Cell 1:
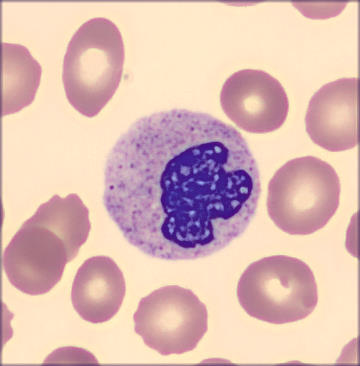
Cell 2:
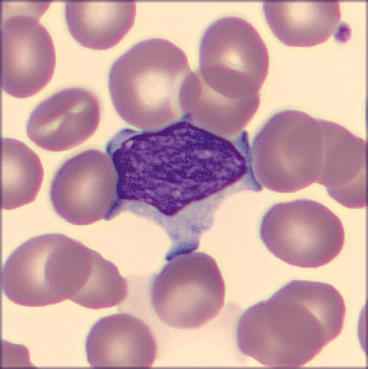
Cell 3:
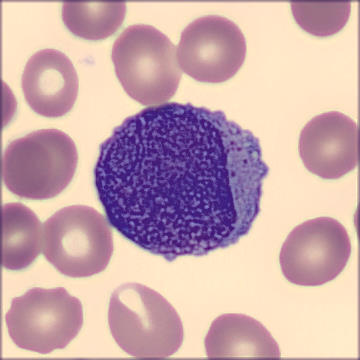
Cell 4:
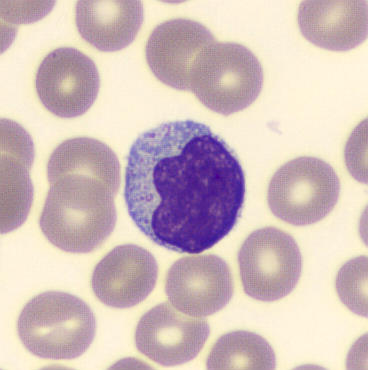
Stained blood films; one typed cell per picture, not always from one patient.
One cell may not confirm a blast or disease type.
Cell 1: neutrophil
Cell 2: hyperbasophilic/activated lymphocyte
Cell 3: acute promyelocytic leukemia (AML-M3) cell
Cell 4: large granular lymphocyte